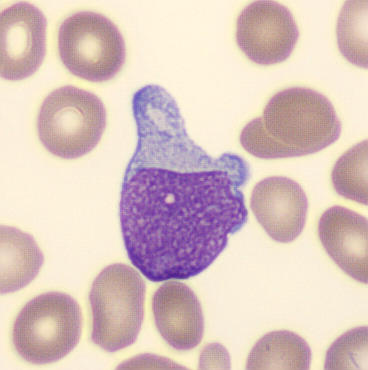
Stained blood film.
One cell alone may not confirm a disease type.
Myeloblast.